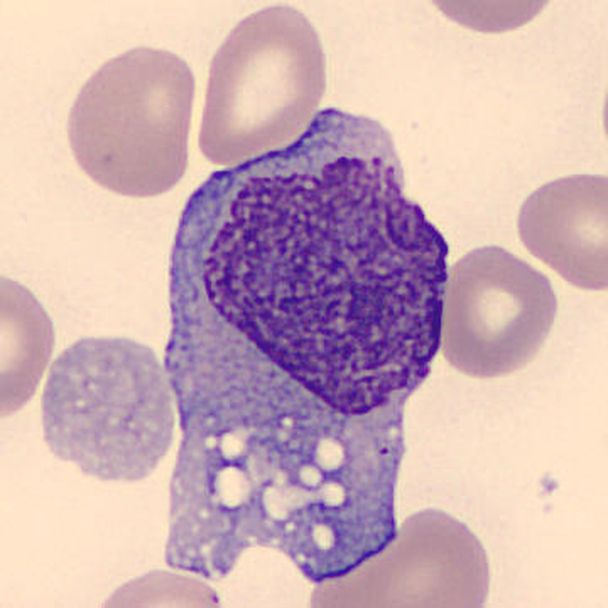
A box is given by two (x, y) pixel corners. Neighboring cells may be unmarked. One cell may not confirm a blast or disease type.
Peripheral blood smear.
(150, 93)-(437, 589): monoblast